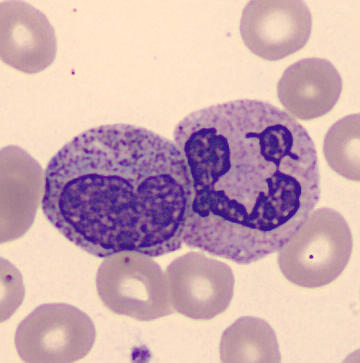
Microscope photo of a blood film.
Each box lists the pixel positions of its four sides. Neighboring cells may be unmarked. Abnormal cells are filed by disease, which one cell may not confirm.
Metamyelocyte: left=39, top=120, right=190, bottom=260